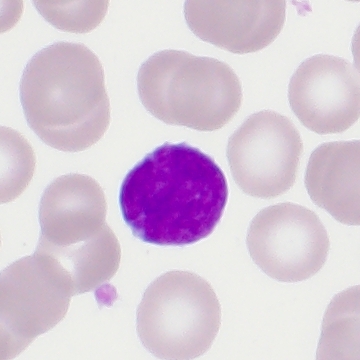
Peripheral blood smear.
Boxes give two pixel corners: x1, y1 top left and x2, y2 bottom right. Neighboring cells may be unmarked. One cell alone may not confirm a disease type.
Follicular lymphoma cell: x1=116 y1=136 x2=230 y2=249